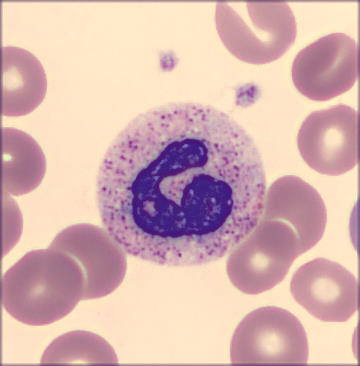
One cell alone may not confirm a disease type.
Peripheral blood smear.
Neutrophil.